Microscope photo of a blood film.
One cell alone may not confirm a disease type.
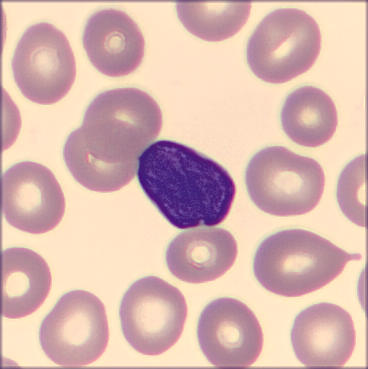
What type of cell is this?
Follicular lymphoma cell.